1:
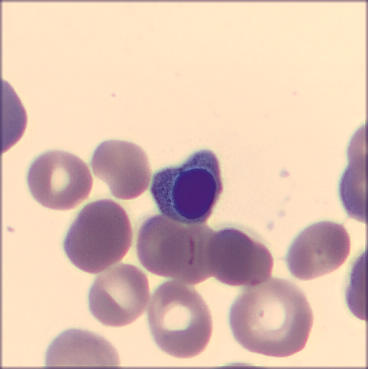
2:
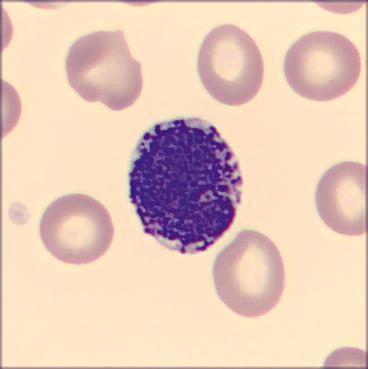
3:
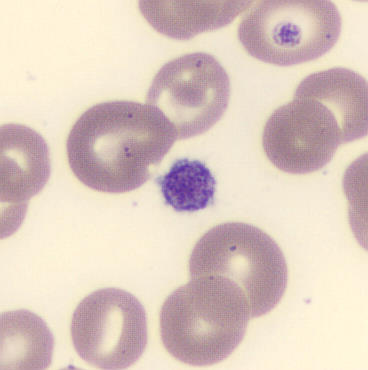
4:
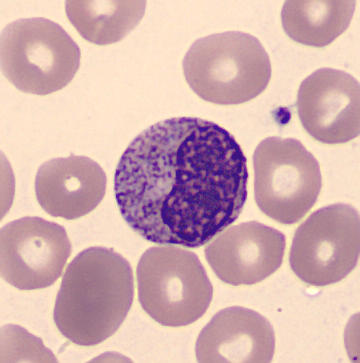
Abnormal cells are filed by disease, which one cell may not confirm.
Cells from blood smears; they may come from different patients.
1: erythroblast
2: basophil
3: giant platelet
4: myelocyte